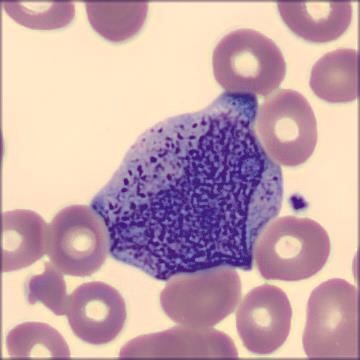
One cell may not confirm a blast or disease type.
Peripheral blood smear.
The cell is an acute promyelocytic leukemia (AML-M3) cell.